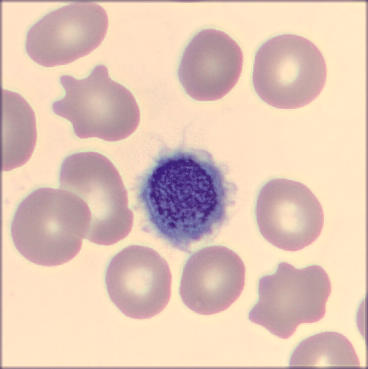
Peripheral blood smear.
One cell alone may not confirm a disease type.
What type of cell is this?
Giant platelet.